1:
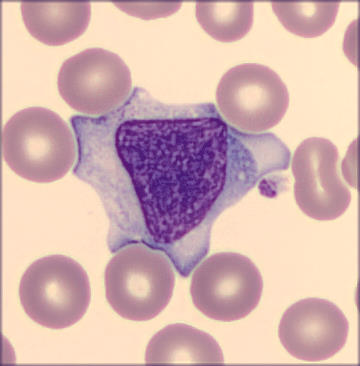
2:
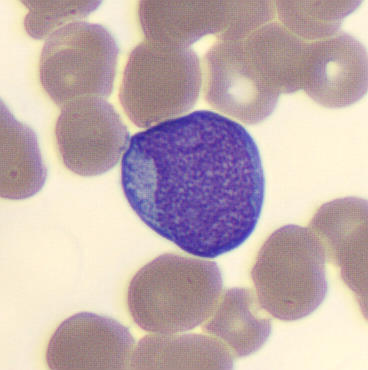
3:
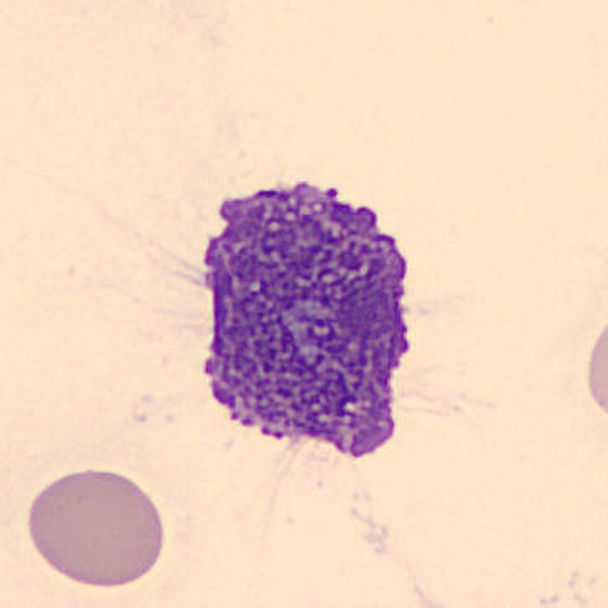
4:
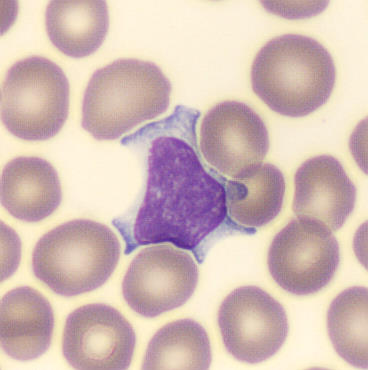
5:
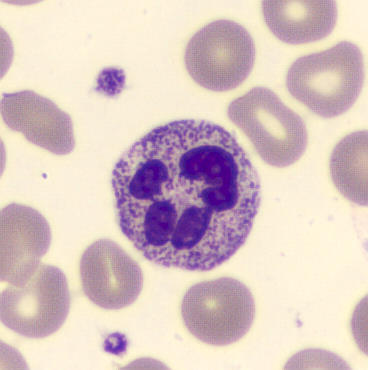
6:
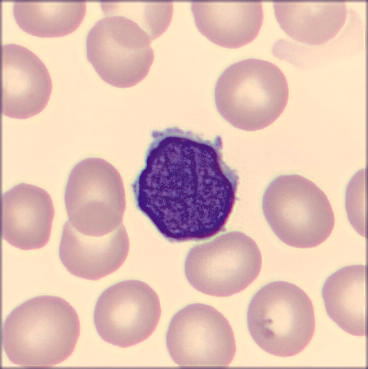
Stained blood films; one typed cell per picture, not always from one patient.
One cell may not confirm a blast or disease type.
1: hyperbasophilic/activated lymphocyte
2: myeloblast
3: lysed cell
4: hyperbasophilic/activated lymphocyte
5: neutrophil
6: Sézary cell